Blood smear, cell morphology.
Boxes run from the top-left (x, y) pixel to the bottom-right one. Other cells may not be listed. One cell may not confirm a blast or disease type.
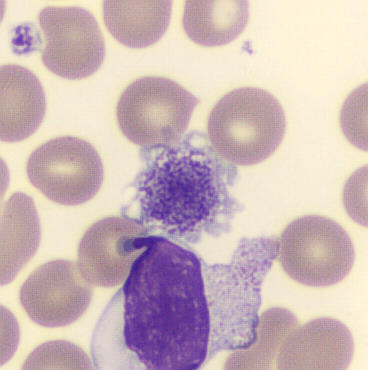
Large granular lymphocyte: (86, 234) to (260, 370)
Giant platelet: (122, 132) to (240, 249)